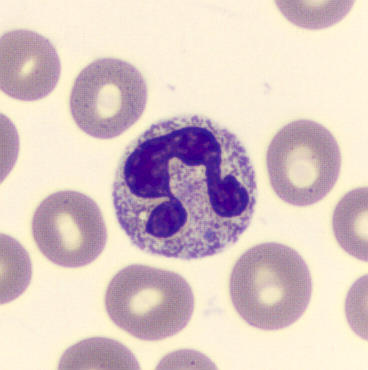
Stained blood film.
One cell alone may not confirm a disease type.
Cell type: neutrophil.